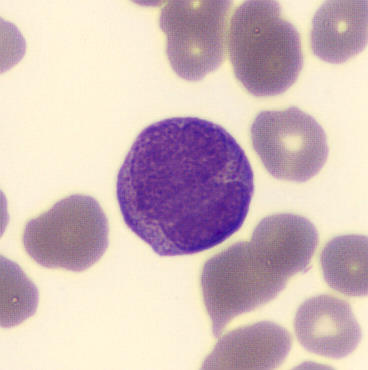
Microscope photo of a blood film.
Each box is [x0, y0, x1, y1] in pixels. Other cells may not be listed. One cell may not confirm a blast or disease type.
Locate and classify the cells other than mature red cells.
Acute promyelocytic leukemia (AML-M3) cell: [114, 115, 257, 260]